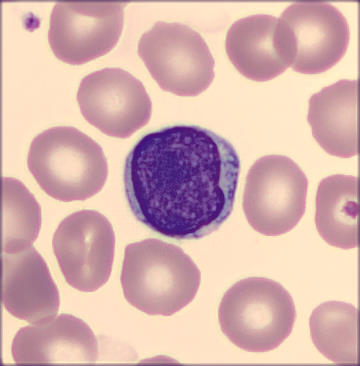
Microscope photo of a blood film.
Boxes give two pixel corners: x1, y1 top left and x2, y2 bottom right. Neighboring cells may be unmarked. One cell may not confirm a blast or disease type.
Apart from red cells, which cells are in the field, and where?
Lymphocyte: x1=123 y1=122 x2=240 y2=240